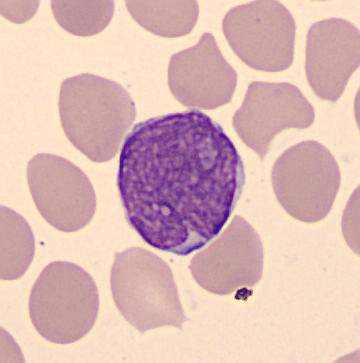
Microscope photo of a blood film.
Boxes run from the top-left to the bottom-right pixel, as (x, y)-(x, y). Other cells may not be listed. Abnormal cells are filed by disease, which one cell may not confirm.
Mantle cell lymphoma cell: (115, 108)-(246, 258)